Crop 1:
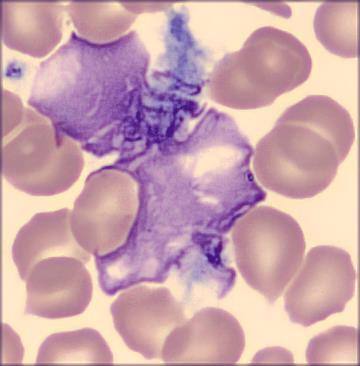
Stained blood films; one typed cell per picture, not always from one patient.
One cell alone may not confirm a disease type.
Lysed cell.
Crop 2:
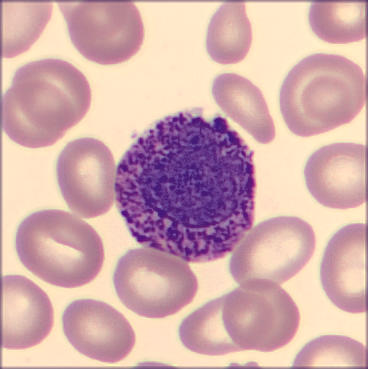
Basophil.
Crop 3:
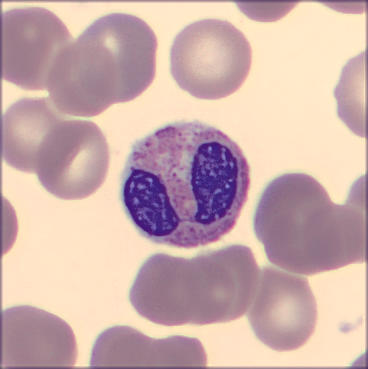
Eosinophil.